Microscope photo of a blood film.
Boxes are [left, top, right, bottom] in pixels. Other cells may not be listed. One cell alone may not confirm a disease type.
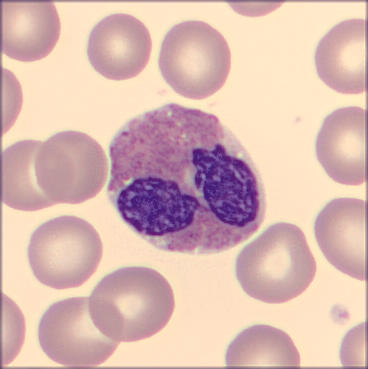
Eosinophil: [105, 101, 264, 256]